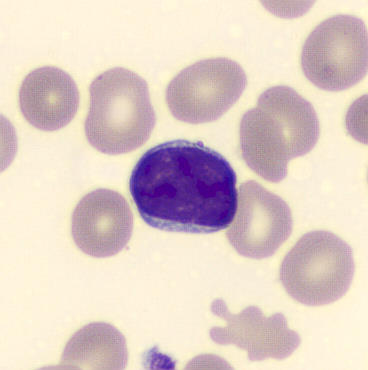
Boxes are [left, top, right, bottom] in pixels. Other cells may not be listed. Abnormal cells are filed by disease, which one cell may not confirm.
Peripheral blood smear.
[127, 136, 240, 237]: chronic lymphocytic leukemia cell